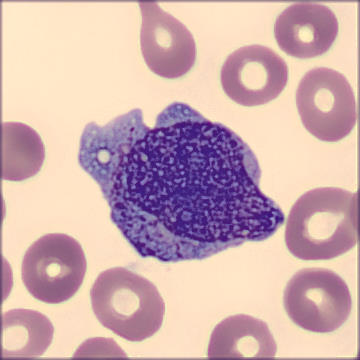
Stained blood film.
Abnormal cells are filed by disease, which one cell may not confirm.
Acute promyelocytic leukemia (AML-M3) cell.